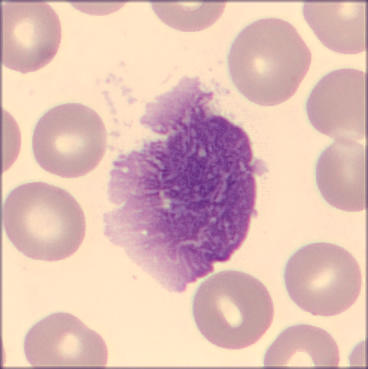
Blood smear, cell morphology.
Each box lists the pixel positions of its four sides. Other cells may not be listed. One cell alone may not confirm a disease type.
left=102, top=78, right=259, bottom=296: lysed cell